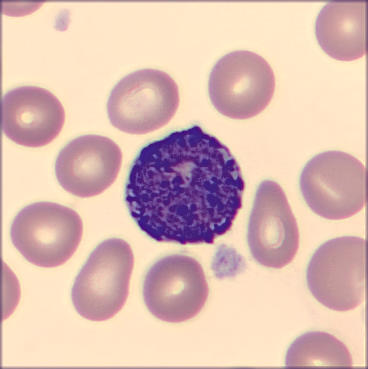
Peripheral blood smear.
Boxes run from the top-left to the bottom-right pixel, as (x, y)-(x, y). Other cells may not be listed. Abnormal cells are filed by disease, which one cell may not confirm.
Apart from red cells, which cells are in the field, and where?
Basophil: (122, 124)-(246, 246)